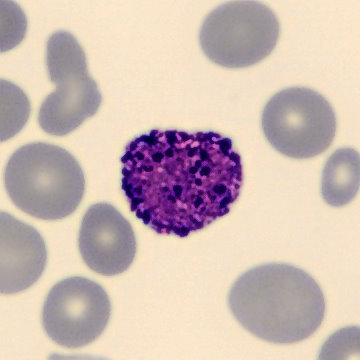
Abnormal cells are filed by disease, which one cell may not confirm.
Stained blood film.
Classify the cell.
Basophil.